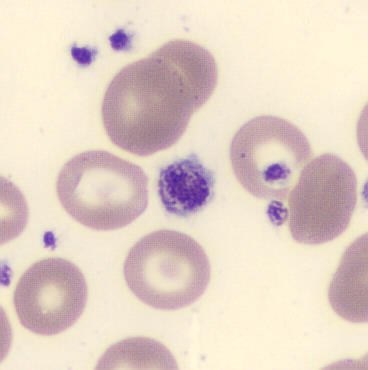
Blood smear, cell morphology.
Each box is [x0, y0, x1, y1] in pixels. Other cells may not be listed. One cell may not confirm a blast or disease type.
Giant platelet: [149, 157, 214, 217]